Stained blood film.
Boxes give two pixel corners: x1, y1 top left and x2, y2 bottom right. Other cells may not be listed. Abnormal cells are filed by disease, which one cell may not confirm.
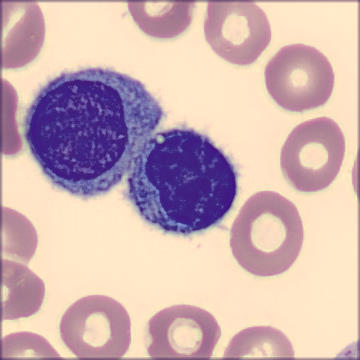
Mantle cell lymphoma cell: x1=22 y1=64 x2=163 y2=200